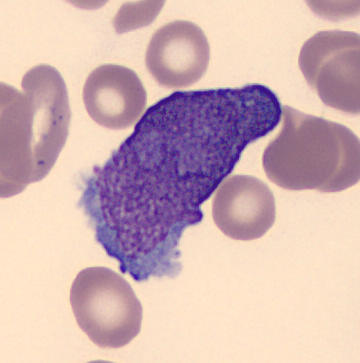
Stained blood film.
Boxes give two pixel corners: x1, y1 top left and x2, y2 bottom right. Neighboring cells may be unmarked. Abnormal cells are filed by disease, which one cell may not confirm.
Acute promyelocytic leukemia (AML-M3) cell: x1=78 y1=87 x2=277 y2=283